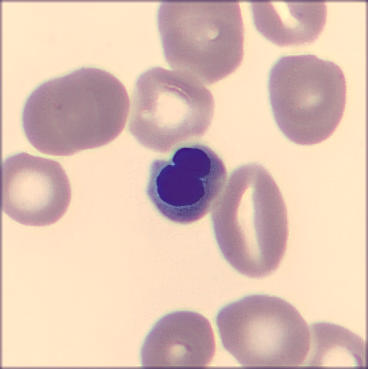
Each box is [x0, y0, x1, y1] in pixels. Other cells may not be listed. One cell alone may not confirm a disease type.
Stained blood film.
Erythroblast: [143, 141, 227, 223]